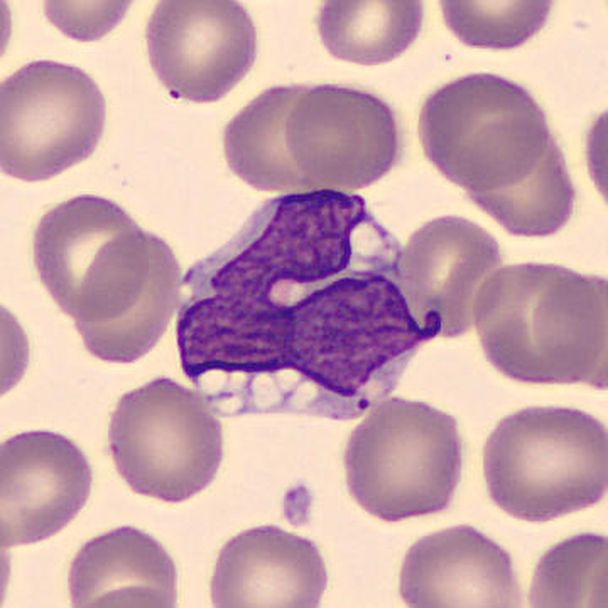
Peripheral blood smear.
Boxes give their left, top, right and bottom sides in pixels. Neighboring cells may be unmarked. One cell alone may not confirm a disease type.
left=172, top=183, right=428, bottom=421: monocyte